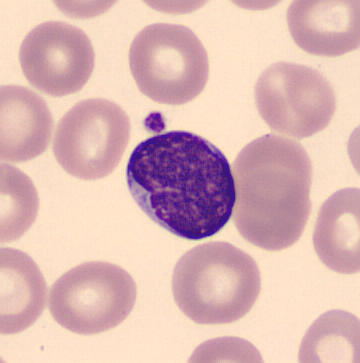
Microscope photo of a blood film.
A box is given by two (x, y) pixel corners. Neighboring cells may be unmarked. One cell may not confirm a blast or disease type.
Chronic lymphocytic leukemia cell: (124, 128)-(236, 240)